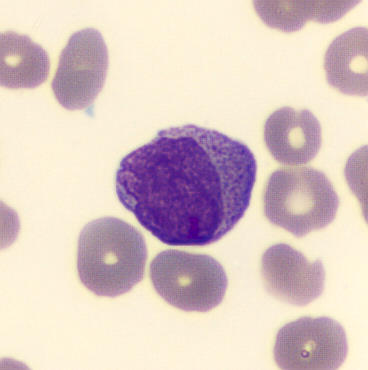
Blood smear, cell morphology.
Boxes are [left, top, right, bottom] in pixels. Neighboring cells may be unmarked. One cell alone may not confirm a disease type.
Acute promyelocytic leukemia (AML-M3) cell: [114, 121, 259, 249]